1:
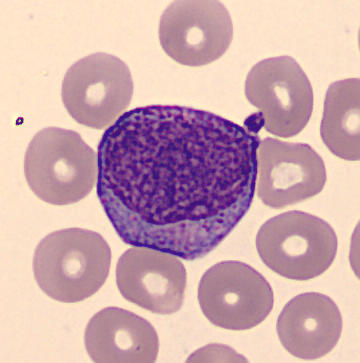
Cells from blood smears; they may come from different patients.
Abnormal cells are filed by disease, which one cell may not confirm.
Promyelocyte.
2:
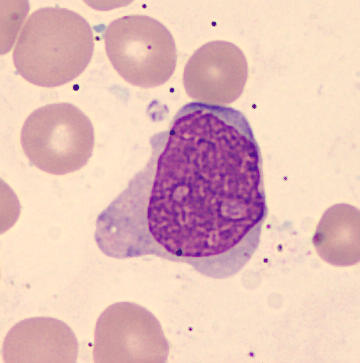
Myeloblast.
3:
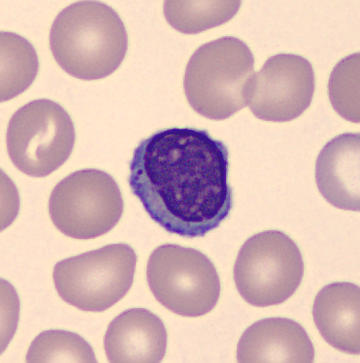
Large granular lymphocyte.
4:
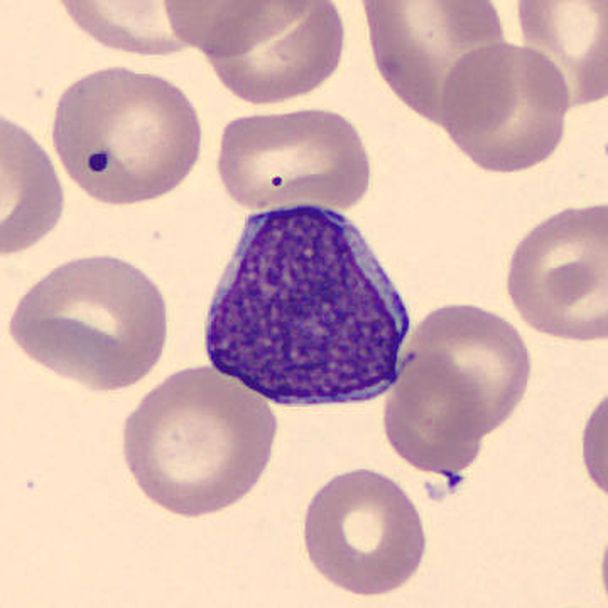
Myeloblast.
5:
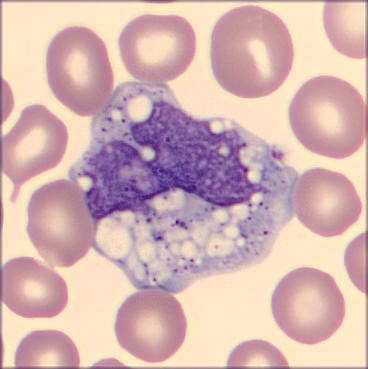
Monocyte.
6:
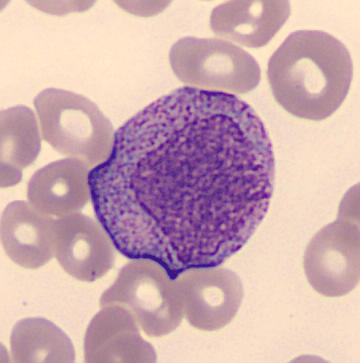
Promyelocyte.